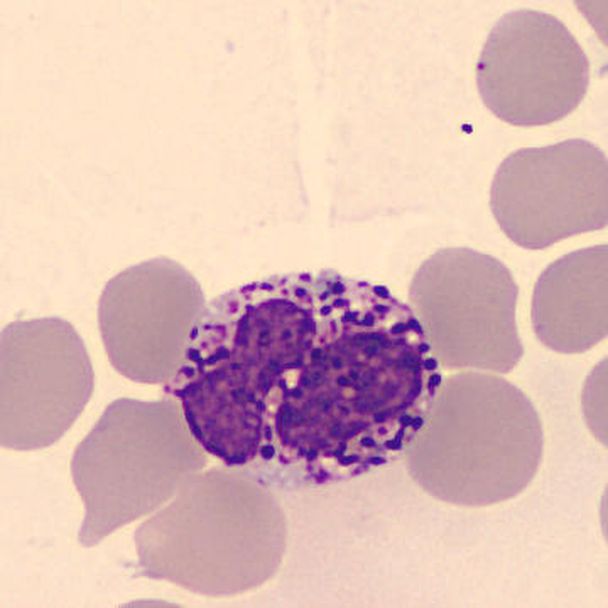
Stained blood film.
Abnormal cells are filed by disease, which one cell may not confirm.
Basophil.